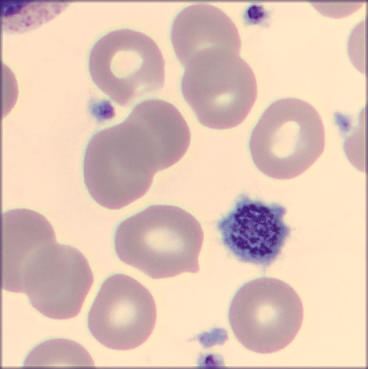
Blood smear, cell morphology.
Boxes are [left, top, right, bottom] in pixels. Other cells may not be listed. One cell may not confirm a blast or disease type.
[215, 196, 290, 266]: giant platelet